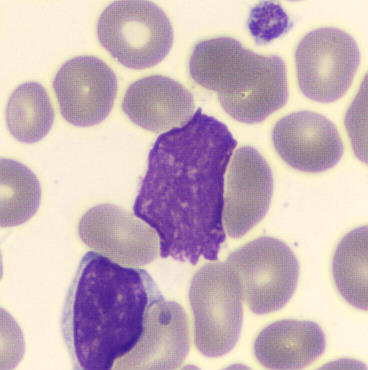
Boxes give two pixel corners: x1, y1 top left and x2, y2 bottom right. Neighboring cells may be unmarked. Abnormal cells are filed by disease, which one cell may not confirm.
Stained blood film.
x1=49 y1=239 x2=156 y2=348: chronic lymphocytic leukemia cell
x1=132 y1=109 x2=240 y2=266: lysed cell